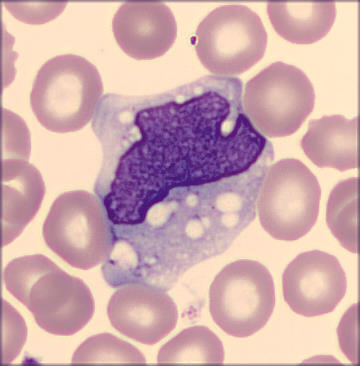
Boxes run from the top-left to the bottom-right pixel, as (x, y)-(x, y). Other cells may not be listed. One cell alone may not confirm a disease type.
Microscope photo of a blood film.
Monocyte: (92, 66)-(273, 289)